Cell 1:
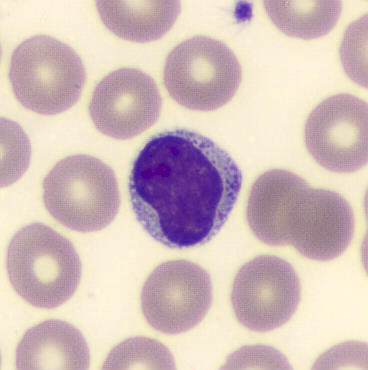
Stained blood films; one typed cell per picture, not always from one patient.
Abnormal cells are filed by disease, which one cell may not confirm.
Large granular lymphocyte.
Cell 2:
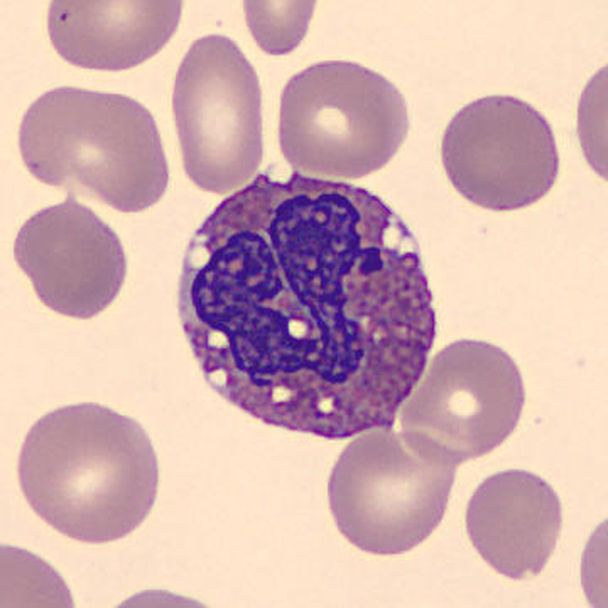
Eosinophil.
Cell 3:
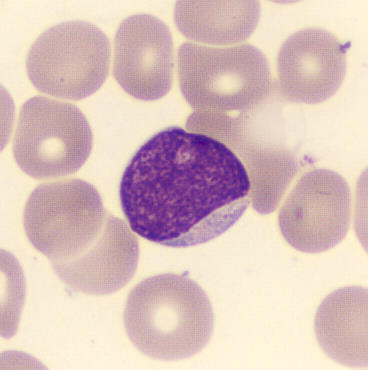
Undifferentiated blast.